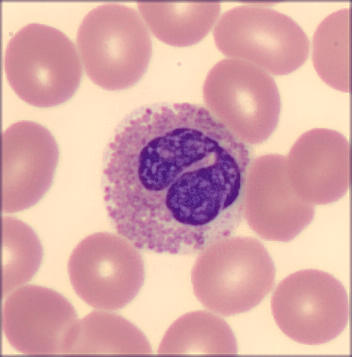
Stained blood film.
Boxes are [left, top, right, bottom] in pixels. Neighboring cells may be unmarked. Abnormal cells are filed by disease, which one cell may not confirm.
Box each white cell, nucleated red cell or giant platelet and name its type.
Eosinophil: [97, 101, 248, 257]